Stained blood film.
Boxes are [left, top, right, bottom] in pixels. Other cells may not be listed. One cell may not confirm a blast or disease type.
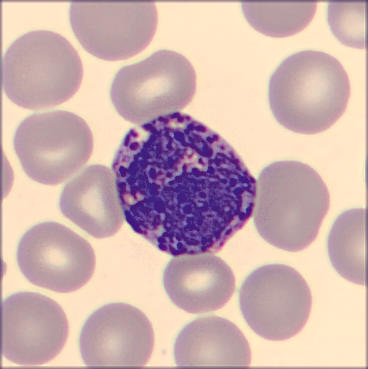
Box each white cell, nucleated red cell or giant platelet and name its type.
Basophil: [108, 108, 256, 258]